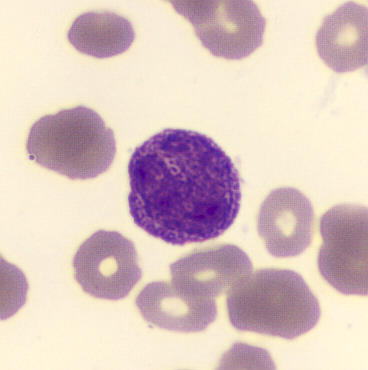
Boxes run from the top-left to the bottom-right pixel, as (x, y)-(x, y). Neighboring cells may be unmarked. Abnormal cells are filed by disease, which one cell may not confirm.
Blood smear, cell morphology.
(126, 125)-(244, 248): acute promyelocytic leukemia (AML-M3) cell